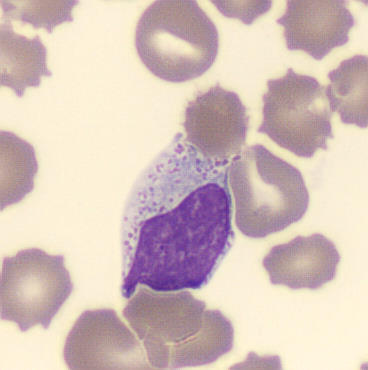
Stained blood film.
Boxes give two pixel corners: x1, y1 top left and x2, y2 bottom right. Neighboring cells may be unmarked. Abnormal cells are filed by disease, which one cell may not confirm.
x1=115 y1=137 x2=237 y2=298: large granular lymphocyte